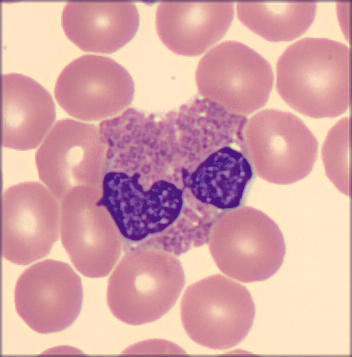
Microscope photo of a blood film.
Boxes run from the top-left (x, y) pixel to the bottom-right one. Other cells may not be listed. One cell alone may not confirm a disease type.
(95, 95) to (255, 257): eosinophil